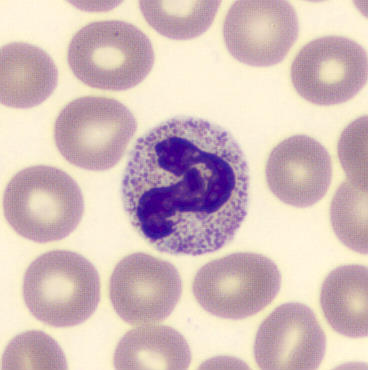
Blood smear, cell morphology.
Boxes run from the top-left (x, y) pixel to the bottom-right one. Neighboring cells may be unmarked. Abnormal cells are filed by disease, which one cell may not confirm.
Neutrophil: (119, 113) to (254, 260)